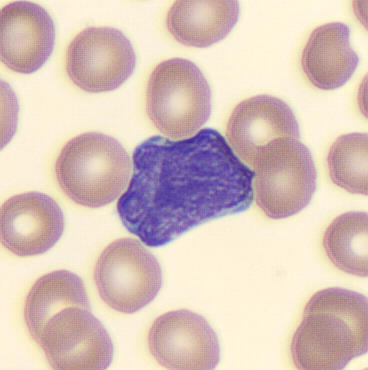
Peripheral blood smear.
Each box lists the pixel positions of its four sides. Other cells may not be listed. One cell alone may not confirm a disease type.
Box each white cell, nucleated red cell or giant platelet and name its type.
Lymphoblast: left=114, top=123, right=258, bottom=250